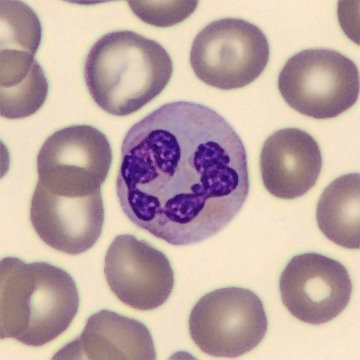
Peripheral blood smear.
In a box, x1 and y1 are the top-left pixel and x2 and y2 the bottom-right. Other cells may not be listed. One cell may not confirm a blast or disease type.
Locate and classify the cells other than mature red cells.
Neutrophil: x1=114 y1=98 x2=253 y2=248